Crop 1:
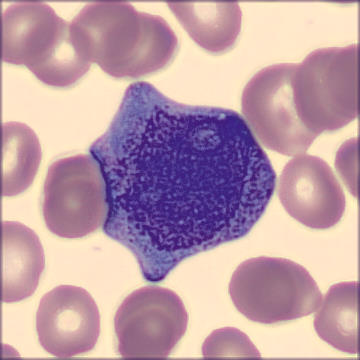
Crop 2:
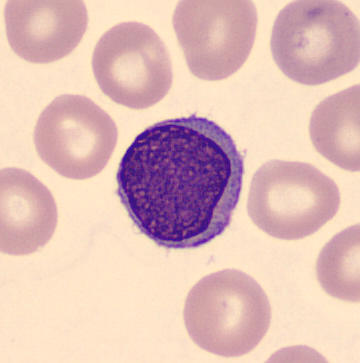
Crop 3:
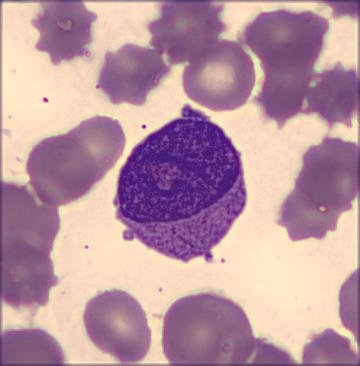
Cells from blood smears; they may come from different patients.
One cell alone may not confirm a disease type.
Crop 1: acute promyelocytic leukemia (AML-M3) cell
Crop 2: marginal zone lymphoma cell
Crop 3: acute promyelocytic leukemia (AML-M3) cell